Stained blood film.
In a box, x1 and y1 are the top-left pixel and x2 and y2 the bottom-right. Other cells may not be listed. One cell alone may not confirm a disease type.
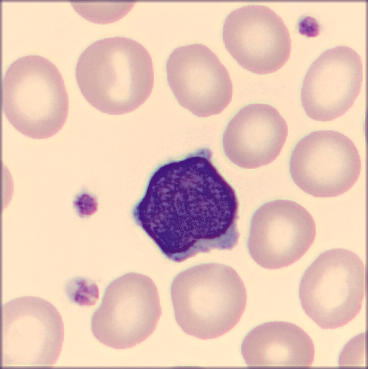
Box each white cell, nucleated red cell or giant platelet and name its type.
Sézary cell: x1=132 y1=145 x2=240 y2=262